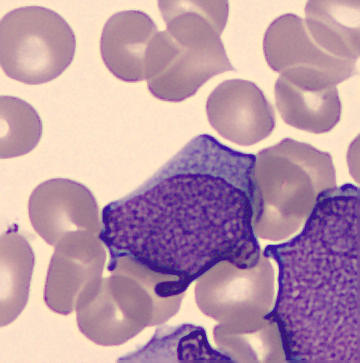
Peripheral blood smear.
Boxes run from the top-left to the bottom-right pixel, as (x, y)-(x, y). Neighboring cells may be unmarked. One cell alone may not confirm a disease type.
(99, 136)-(259, 293): myeloblast
(267, 181)-(360, 362): myeloblast